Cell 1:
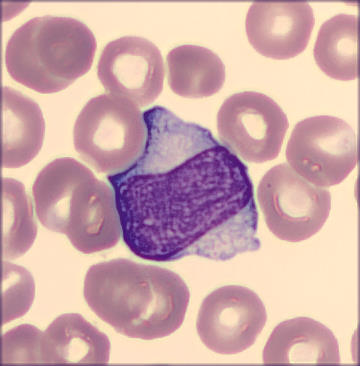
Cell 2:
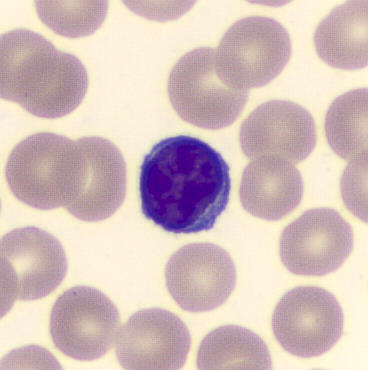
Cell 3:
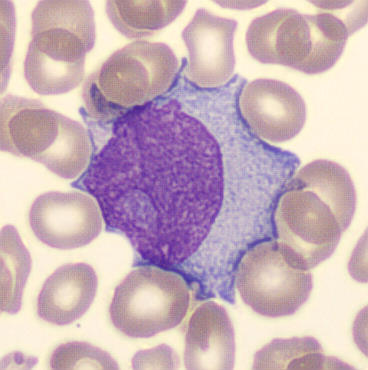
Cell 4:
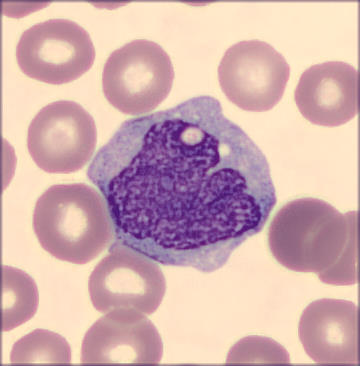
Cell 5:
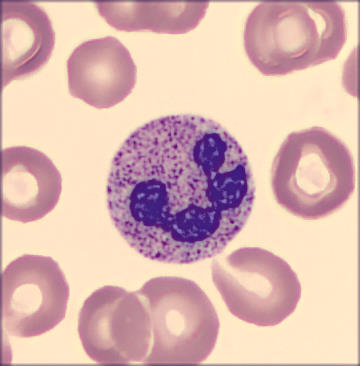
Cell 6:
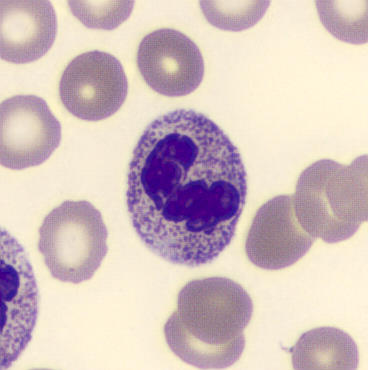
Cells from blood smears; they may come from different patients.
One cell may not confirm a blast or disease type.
Cell 1: hyperbasophilic/activated lymphocyte
Cell 2: lymphocyte
Cell 3: monoblast
Cell 4: monocyte
Cell 5: neutrophil
Cell 6: neutrophil